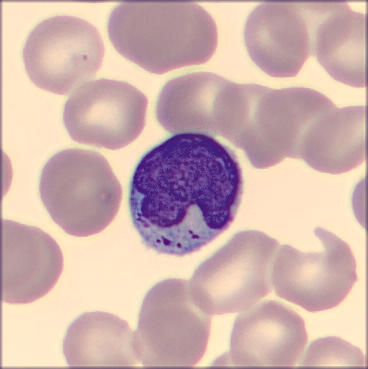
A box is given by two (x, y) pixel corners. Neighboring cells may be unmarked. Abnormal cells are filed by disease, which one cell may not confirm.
Stained blood film.
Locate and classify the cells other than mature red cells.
Large granular lymphocyte: (127, 131)-(242, 258)